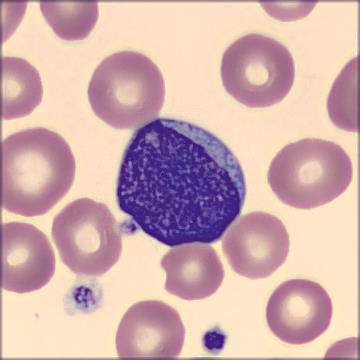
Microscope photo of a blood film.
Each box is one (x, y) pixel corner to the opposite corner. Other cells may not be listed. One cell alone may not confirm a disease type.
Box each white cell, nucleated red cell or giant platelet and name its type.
Undifferentiated blast: (114, 115) to (248, 247)